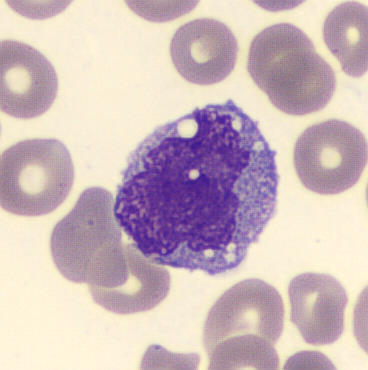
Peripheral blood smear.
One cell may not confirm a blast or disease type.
The cell is a monocyte.